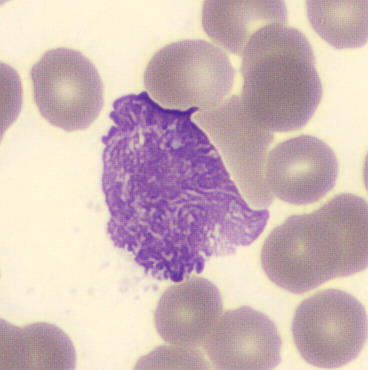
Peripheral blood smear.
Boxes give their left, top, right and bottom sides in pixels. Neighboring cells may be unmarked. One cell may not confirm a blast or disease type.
left=94, top=89, right=264, bottom=286: lysed cell